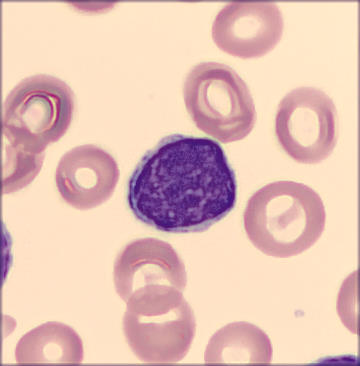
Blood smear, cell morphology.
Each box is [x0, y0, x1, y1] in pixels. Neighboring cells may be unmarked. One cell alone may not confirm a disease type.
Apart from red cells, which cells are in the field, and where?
Chronic lymphocytic leukemia cell: [124, 132, 238, 235]